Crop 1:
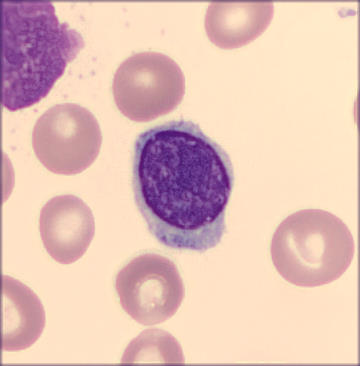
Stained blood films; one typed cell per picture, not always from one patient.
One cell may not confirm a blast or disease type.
Chronic lymphocytic leukemia cell.
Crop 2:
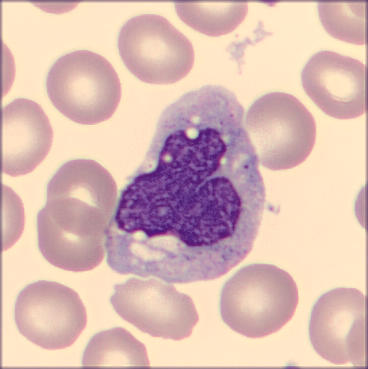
Monocyte.